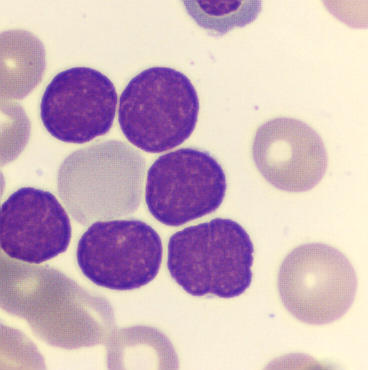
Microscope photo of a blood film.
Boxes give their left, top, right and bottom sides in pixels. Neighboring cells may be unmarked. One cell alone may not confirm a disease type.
left=0, top=185, right=74, bottom=264: follicular lymphoma cell
left=37, top=44, right=112, bottom=146: follicular lymphoma cell
left=74, top=218, right=163, bottom=291: follicular lymphoma cell
left=117, top=62, right=201, bottom=152: follicular lymphoma cell
left=144, top=145, right=227, bottom=226: follicular lymphoma cell
left=164, top=217, right=257, bottom=299: follicular lymphoma cell
6 cells are marked: follicular lymphoma cell (6).